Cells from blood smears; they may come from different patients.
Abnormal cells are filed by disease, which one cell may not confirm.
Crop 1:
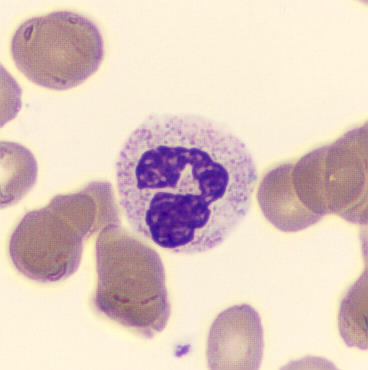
Neutrophil.
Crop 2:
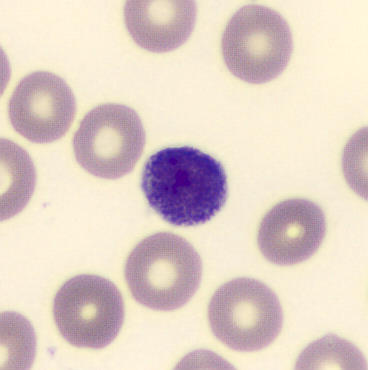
Giant platelet.